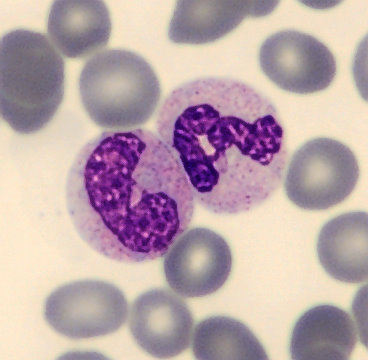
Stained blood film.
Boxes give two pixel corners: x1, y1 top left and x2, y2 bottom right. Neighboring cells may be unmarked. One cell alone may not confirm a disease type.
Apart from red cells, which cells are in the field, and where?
Neutrophil: x1=65 y1=126 x2=195 y2=263
Neutrophil: x1=158 y1=75 x2=290 y2=217